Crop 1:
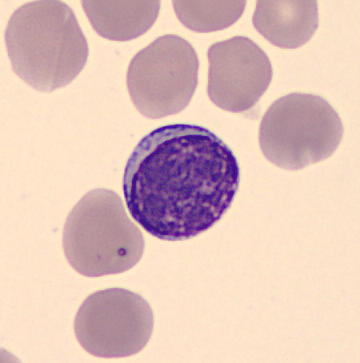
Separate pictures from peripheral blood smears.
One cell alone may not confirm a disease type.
Chronic lymphocytic leukemia cell.
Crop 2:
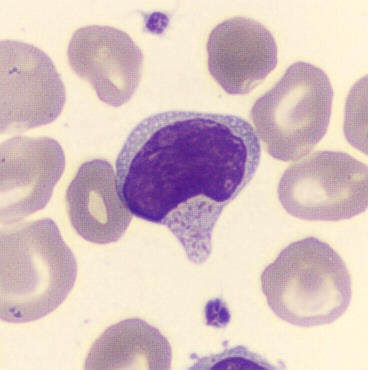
Large granular lymphocyte.